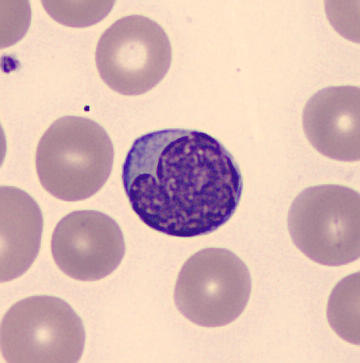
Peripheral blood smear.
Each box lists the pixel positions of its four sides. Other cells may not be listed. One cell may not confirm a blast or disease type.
left=121, top=124, right=243, bottom=238: chronic lymphocytic leukemia cell